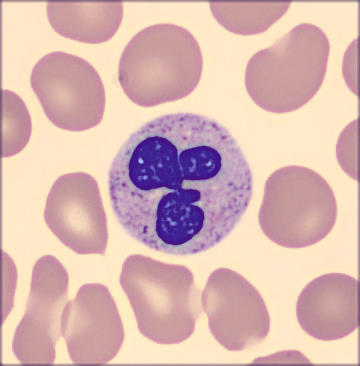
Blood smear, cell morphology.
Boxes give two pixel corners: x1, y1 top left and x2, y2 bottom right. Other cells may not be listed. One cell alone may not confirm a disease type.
x1=106 y1=110 x2=254 y2=259: neutrophil